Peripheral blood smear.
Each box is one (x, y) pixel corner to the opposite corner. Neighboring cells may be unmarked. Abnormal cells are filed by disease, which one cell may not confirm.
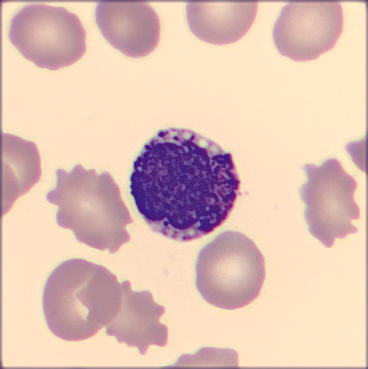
Basophil: (128, 124) to (241, 242)